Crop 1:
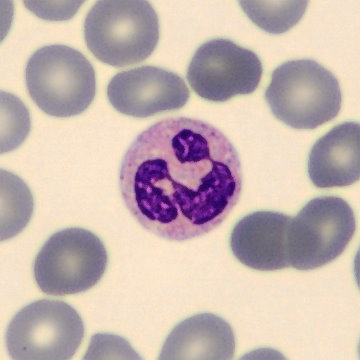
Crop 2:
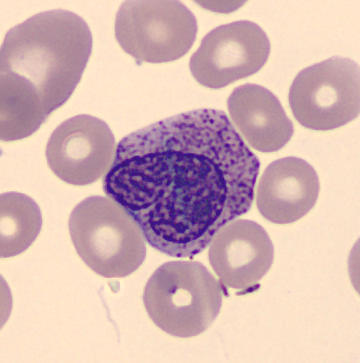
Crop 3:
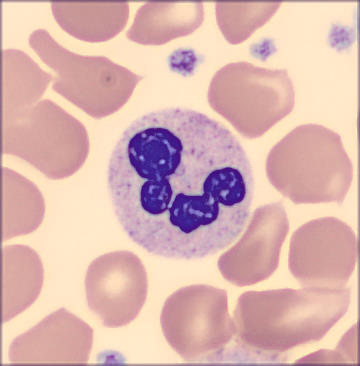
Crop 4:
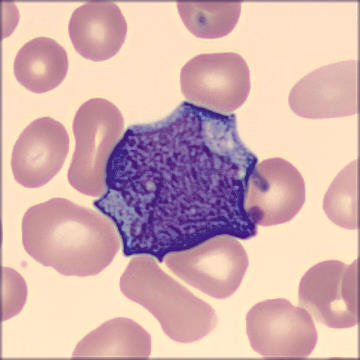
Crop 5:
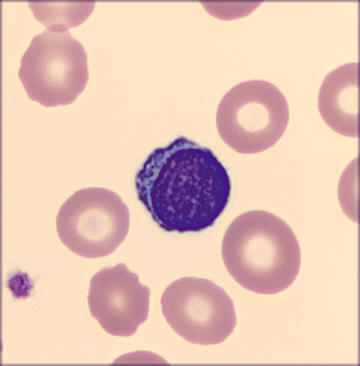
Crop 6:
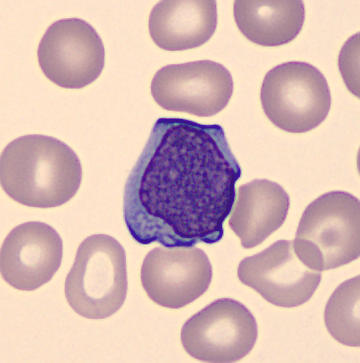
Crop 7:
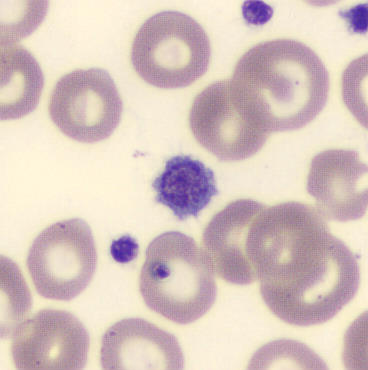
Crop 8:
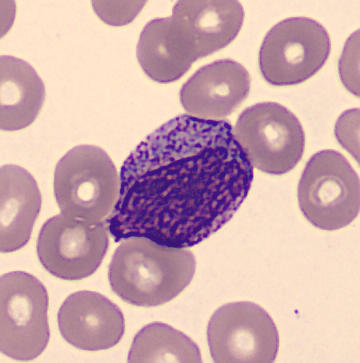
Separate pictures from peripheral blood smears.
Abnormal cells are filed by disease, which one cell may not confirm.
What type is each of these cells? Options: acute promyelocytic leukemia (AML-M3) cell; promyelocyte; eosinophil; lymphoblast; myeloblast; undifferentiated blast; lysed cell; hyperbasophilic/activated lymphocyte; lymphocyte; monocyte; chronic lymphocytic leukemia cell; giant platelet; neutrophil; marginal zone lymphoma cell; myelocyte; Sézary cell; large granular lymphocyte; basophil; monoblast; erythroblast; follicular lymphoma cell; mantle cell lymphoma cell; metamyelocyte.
Crop 1: neutrophil
Crop 2: metamyelocyte
Crop 3: neutrophil
Crop 4: lymphoblast
Crop 5: lymphocyte
Crop 6: hyperbasophilic/activated lymphocyte
Crop 7: giant platelet
Crop 8: myelocyte